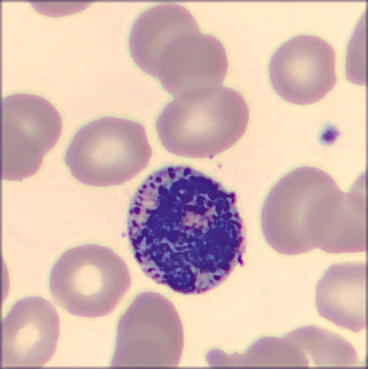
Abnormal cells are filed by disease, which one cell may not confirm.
Blood smear, cell morphology.
Cell type: basophil.